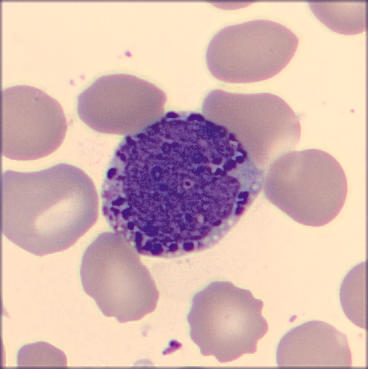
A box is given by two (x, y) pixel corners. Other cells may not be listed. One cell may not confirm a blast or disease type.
Peripheral blood smear.
Basophil: (100, 107)-(261, 259)